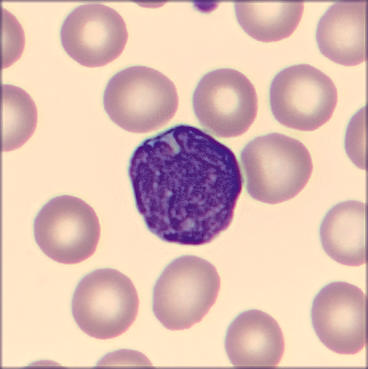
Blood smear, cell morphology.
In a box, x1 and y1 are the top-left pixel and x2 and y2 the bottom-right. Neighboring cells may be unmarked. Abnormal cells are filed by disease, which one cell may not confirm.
x1=127 y1=123 x2=242 y2=247: lymphoblast